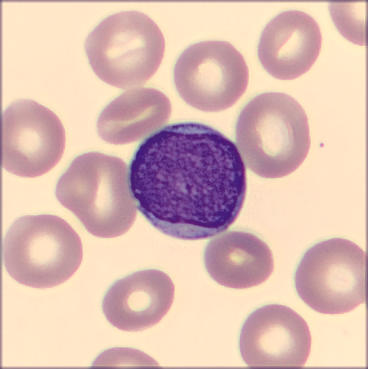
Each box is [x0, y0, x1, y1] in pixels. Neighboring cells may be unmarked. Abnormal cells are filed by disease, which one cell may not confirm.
Stained blood film.
Undifferentiated blast: [126, 119, 247, 241]